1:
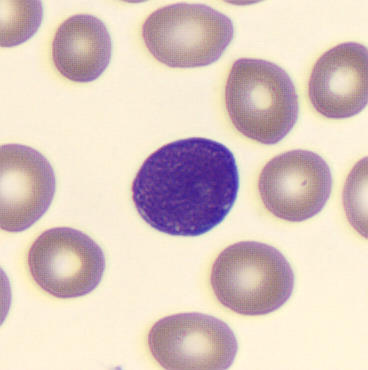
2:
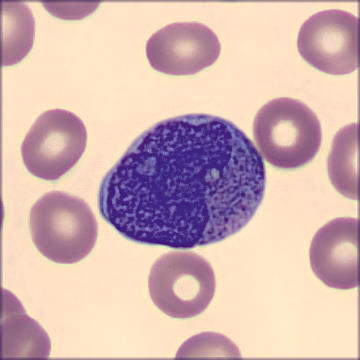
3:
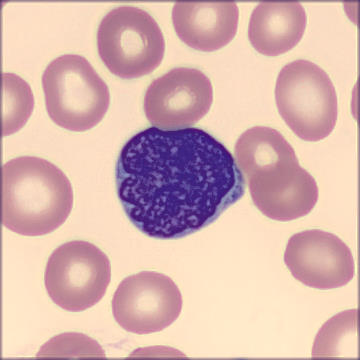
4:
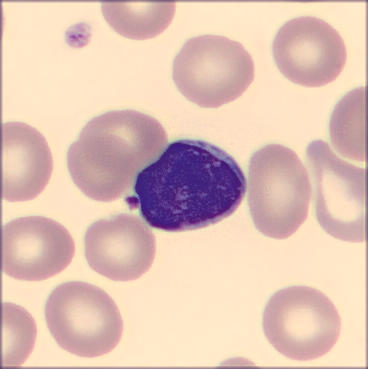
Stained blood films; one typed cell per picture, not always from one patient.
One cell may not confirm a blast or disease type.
1: lymphoblast
2: acute promyelocytic leukemia (AML-M3) cell
3: undifferentiated blast
4: chronic lymphocytic leukemia cell